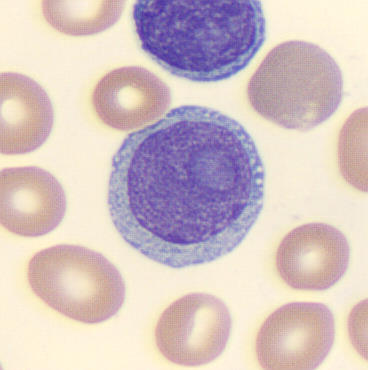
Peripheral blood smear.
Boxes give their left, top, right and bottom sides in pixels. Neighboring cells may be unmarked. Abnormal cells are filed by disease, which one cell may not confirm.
Mantle cell lymphoma cell: left=104, top=102, right=271, bottom=270
Mantle cell lymphoma cell: left=123, top=0, right=256, bottom=90